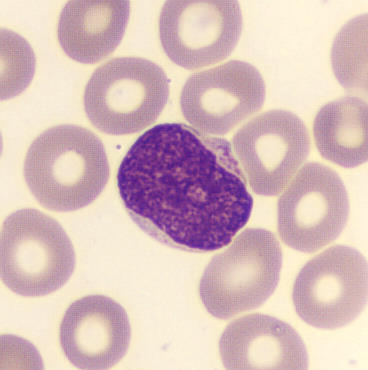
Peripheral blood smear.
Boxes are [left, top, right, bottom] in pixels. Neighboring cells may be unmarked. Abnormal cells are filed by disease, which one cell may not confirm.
[114, 120, 253, 255]: myeloblast